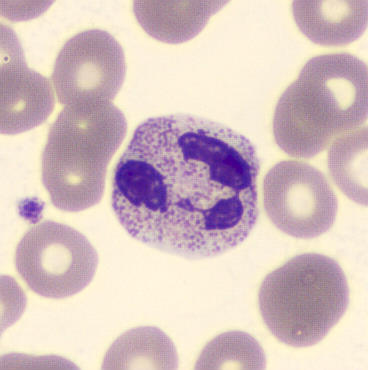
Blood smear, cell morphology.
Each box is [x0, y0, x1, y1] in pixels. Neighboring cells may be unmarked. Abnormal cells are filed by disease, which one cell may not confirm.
[109, 110, 263, 262]: neutrophil